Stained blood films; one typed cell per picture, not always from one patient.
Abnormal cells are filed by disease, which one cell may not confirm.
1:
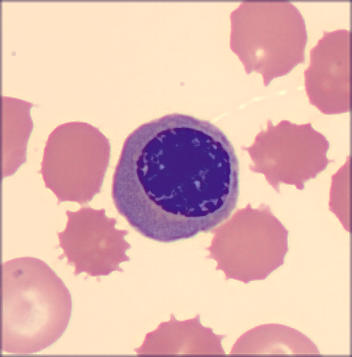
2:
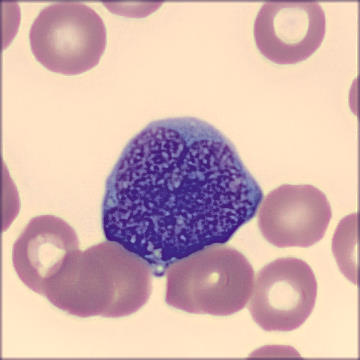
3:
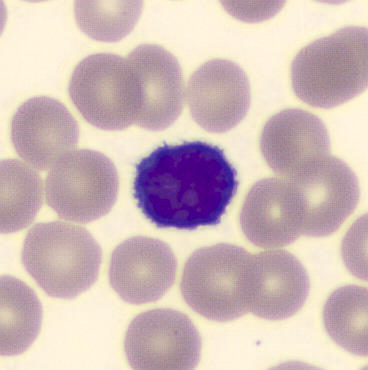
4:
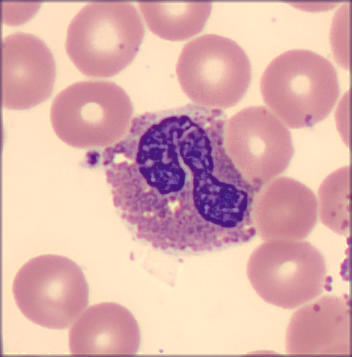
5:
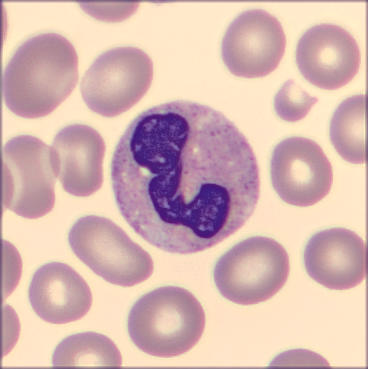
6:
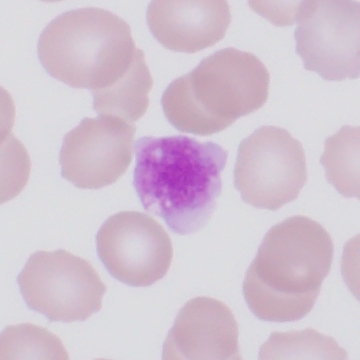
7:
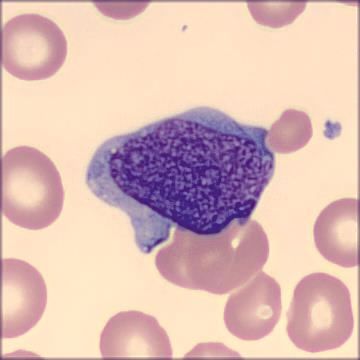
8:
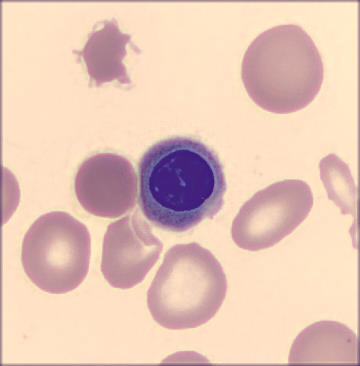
1: erythroblast
2: undifferentiated blast
3: lymphocyte
4: eosinophil
5: neutrophil
6: giant platelet
7: undifferentiated blast
8: erythroblast